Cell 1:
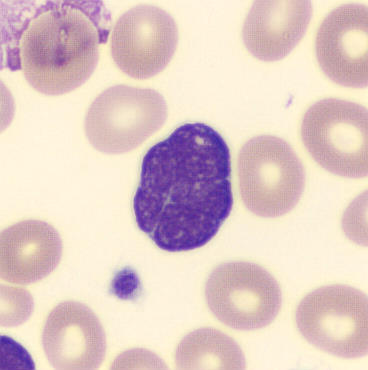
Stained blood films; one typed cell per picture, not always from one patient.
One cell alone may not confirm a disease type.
Mantle cell lymphoma cell.
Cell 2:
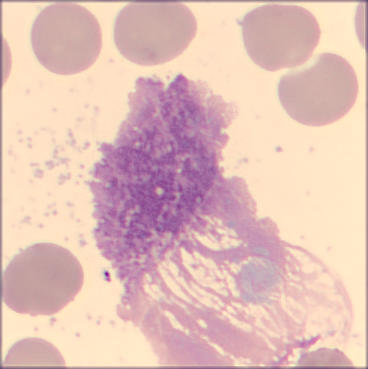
Lysed cell.
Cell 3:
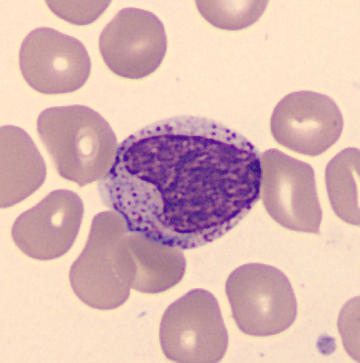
Myelocyte.
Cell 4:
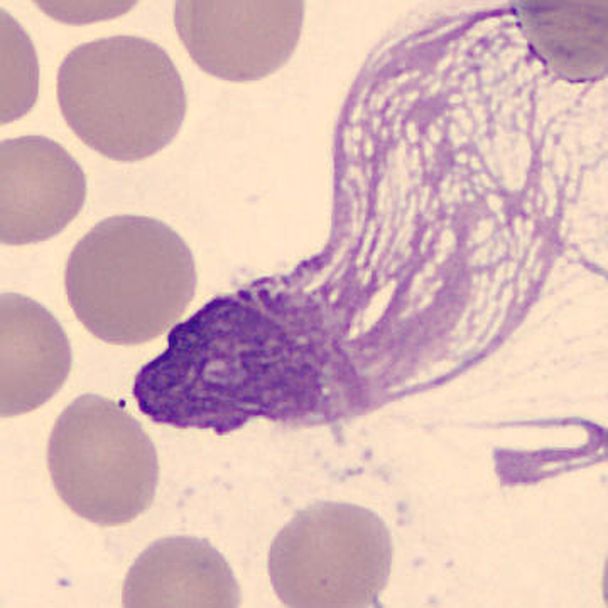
Lysed cell.
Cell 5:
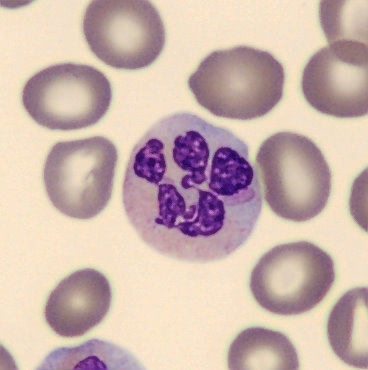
Neutrophil.
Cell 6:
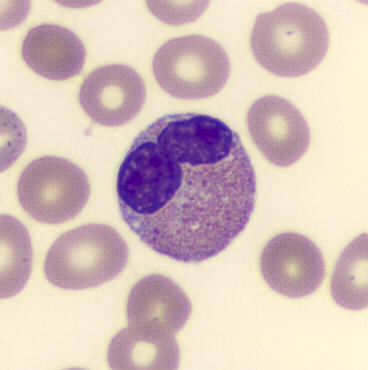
Eosinophil.